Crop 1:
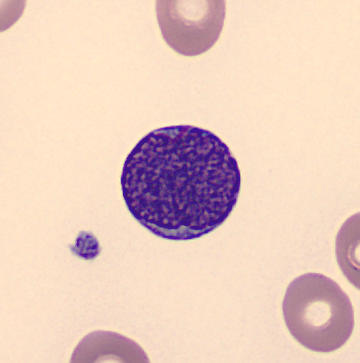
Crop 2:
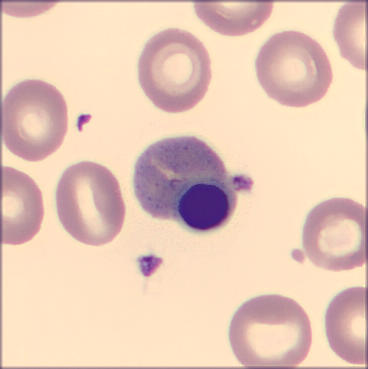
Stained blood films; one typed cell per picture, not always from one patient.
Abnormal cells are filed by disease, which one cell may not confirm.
Crop 1: monoblast
Crop 2: erythroblast